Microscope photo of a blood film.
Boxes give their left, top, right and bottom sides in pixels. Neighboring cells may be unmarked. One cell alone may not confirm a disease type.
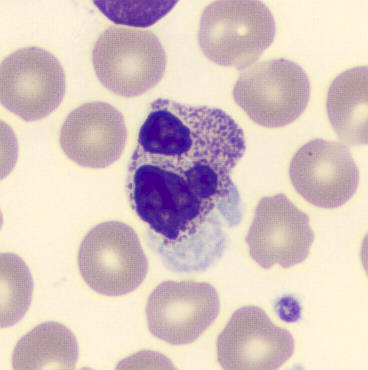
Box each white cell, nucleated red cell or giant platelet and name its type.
Neutrophil: left=125, top=97, right=248, bottom=274